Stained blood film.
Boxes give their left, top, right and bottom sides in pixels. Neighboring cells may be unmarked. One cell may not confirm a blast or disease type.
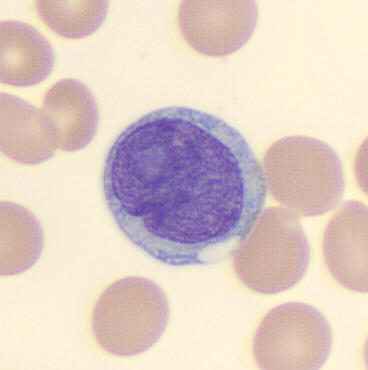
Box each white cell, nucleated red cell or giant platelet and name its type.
Mantle cell lymphoma cell: left=98, top=102, right=266, bottom=270